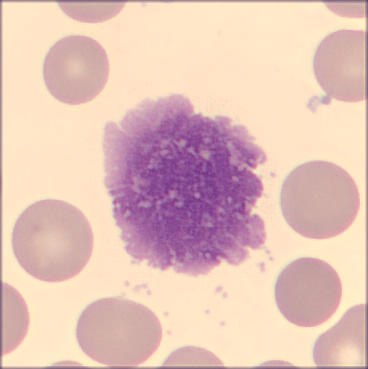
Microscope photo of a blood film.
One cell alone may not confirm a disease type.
Lysed cell.